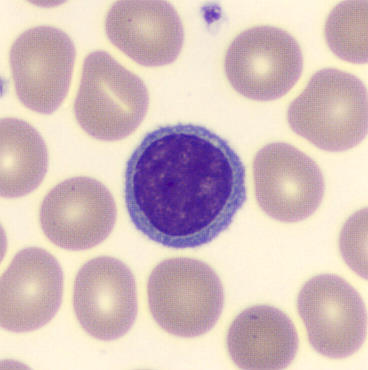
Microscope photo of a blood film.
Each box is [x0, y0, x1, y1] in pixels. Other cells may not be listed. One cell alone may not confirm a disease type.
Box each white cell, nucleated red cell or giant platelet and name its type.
Lymphocyte: [121, 120, 249, 250]